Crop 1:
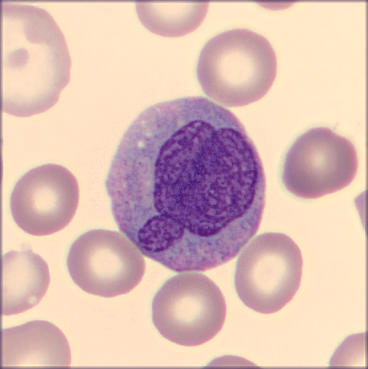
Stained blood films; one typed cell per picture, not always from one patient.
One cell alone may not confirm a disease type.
Monocyte.
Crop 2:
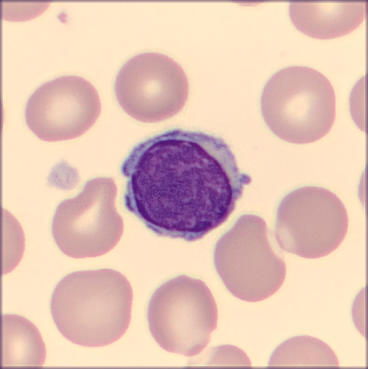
Lymphocyte.
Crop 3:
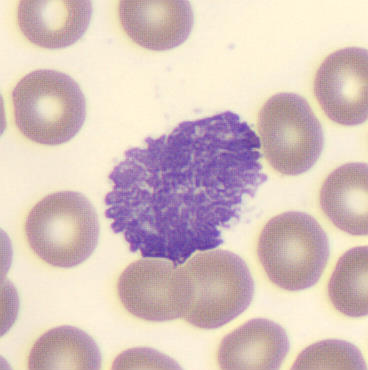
Lysed cell.
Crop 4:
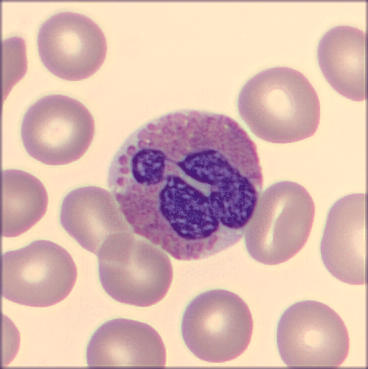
Eosinophil.